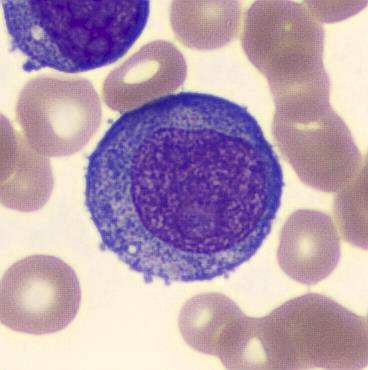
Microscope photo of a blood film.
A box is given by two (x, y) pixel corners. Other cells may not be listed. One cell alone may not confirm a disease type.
(82, 89)-(283, 288): monoblast